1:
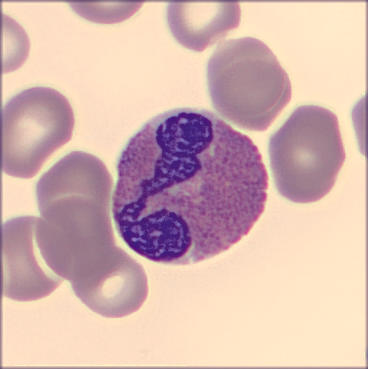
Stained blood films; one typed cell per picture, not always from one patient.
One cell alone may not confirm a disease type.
Eosinophil.
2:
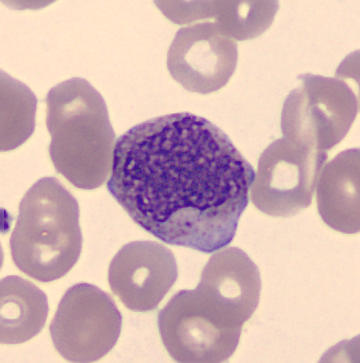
Myelocyte.
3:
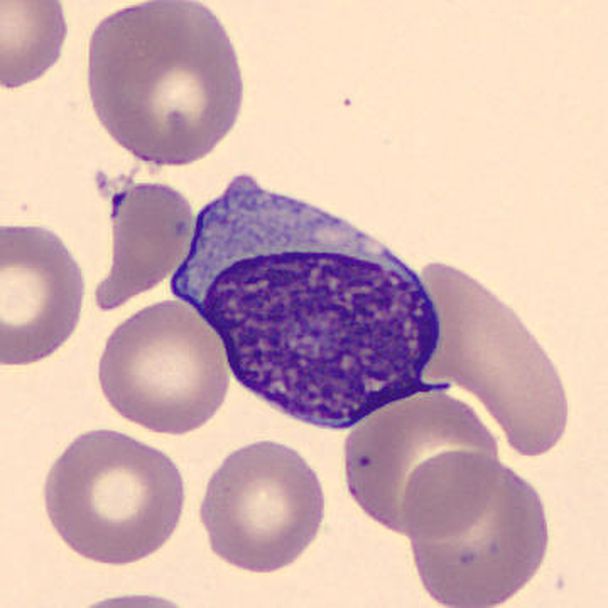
Myeloblast.
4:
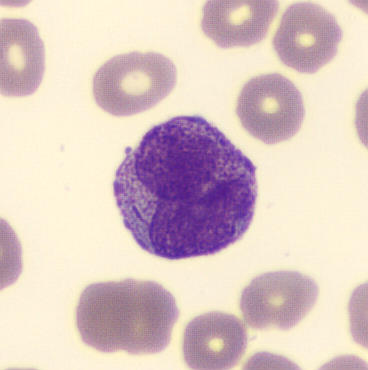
Acute promyelocytic leukemia (AML-M3) cell.
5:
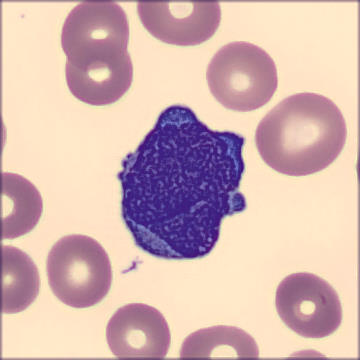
Acute promyelocytic leukemia (AML-M3) cell.
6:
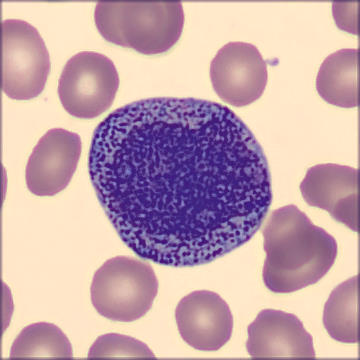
Acute promyelocytic leukemia (AML-M3) cell.